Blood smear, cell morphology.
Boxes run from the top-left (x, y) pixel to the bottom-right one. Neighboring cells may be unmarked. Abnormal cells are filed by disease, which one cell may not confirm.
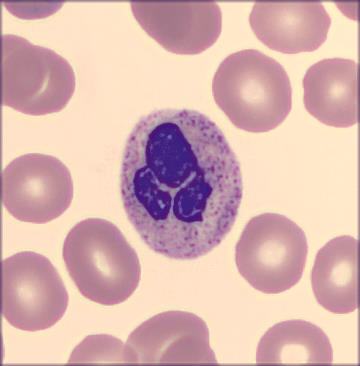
Neutrophil: (117, 105) to (244, 258)